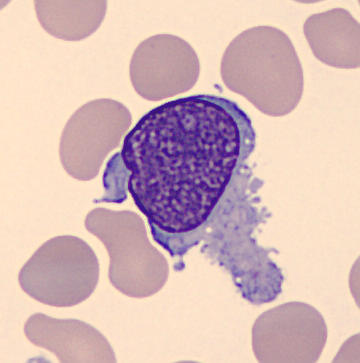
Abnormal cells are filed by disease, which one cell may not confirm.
Microscope photo of a blood film.
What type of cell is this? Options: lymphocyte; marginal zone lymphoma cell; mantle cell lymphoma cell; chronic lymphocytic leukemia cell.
Mantle cell lymphoma cell.